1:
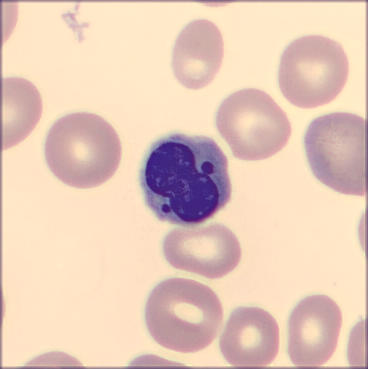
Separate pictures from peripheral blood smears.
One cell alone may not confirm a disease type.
Erythroblast.
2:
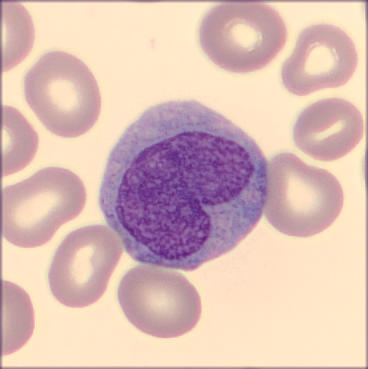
Monocyte.
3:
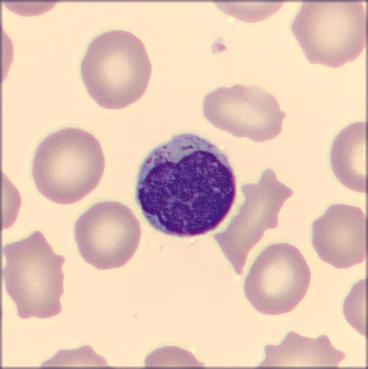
Large granular lymphocyte.
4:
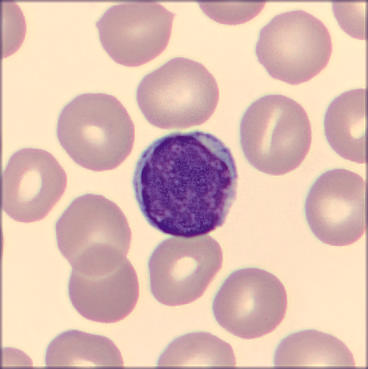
Chronic lymphocytic leukemia cell.
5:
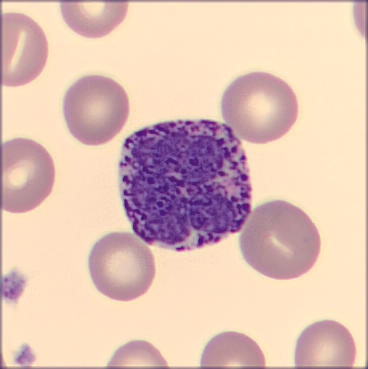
Basophil.
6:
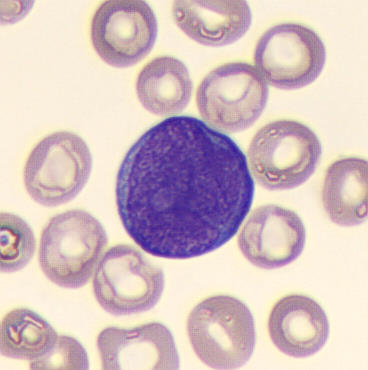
Acute promyelocytic leukemia (AML-M3) cell.